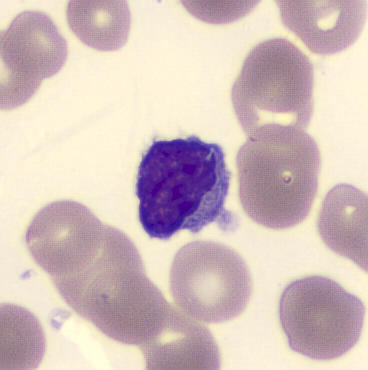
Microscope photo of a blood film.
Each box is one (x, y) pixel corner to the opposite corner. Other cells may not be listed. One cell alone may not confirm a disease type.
Lymphocyte: (133, 134) to (232, 239)